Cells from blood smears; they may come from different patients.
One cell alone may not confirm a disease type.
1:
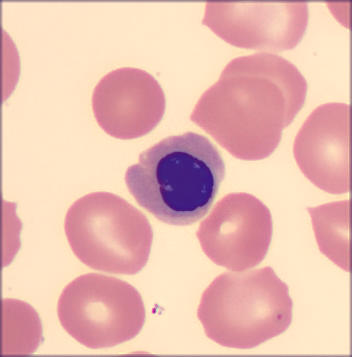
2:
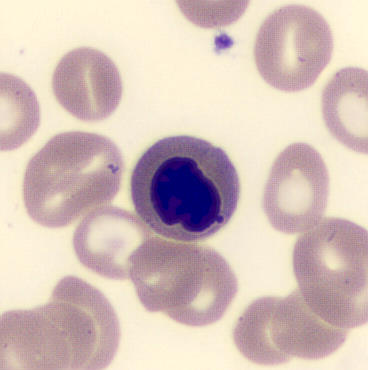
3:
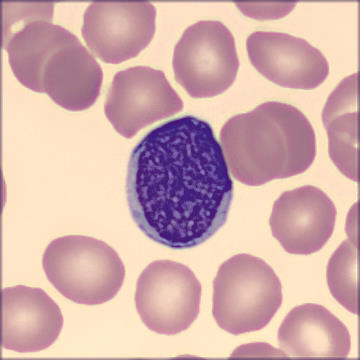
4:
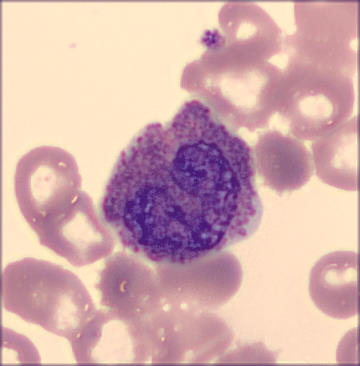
1: erythroblast
2: erythroblast
3: mantle cell lymphoma cell
4: eosinophil